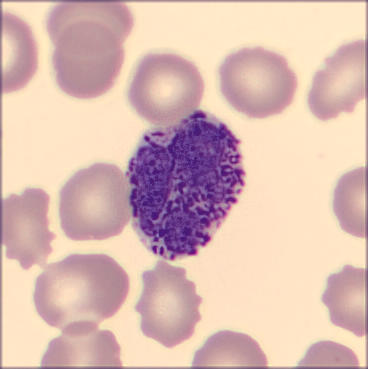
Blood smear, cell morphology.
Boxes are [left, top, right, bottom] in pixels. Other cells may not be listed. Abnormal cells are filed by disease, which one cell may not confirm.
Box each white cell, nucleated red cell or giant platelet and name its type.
Basophil: [123, 107, 247, 258]